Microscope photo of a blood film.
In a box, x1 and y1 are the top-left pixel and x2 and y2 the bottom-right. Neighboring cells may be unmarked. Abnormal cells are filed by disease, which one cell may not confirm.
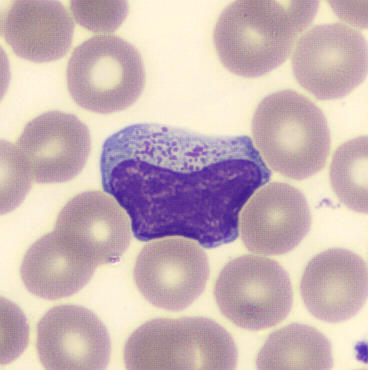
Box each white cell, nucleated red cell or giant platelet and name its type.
Large granular lymphocyte: x1=97 y1=117 x2=267 y2=250